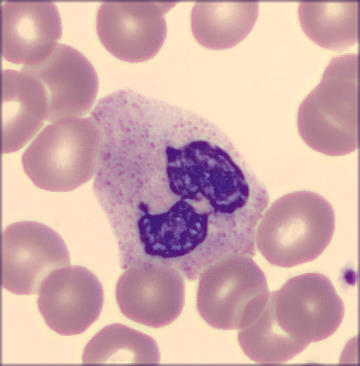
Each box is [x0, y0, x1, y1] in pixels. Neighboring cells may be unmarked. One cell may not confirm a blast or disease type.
Microscope photo of a blood film.
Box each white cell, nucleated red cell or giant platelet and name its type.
Neutrophil: [90, 92, 268, 283]